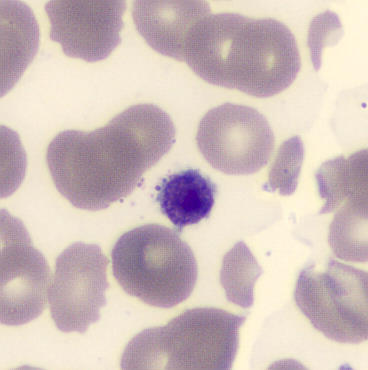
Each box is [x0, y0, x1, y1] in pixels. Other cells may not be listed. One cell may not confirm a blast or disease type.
Microscope photo of a blood film.
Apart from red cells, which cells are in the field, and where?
Giant platelet: [154, 166, 216, 226]